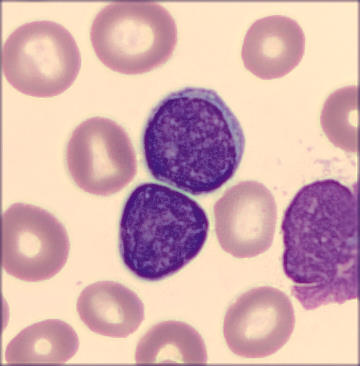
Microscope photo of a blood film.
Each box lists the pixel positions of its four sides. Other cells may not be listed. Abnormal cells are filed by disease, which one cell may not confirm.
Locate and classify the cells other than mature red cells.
Chronic lymphocytic leukemia cell: left=116, top=179, right=208, bottom=281
Chronic lymphocytic leukemia cell: left=140, top=84, right=245, bottom=195